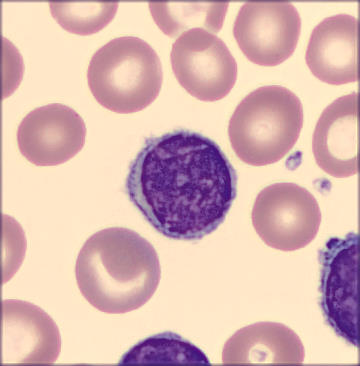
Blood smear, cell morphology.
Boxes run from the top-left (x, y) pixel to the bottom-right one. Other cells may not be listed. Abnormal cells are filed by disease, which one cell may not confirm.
(125, 127) to (237, 242): chronic lymphocytic leukemia cell